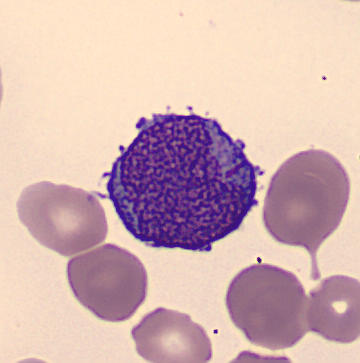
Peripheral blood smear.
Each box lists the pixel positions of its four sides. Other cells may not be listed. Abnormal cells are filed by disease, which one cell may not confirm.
Monoblast: left=105, top=108, right=258, bottom=252